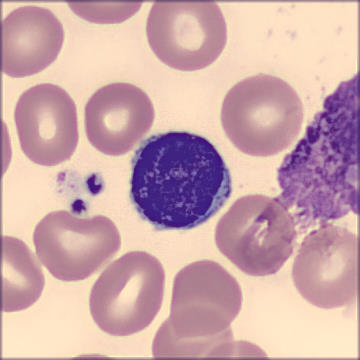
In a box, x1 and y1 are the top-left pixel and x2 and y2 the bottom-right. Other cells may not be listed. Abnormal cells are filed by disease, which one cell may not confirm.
Blood smear, cell morphology.
Chronic lymphocytic leukemia cell: x1=128 y1=129 x2=232 y2=232
Lysed cell: x1=267 y1=81 x2=360 y2=225